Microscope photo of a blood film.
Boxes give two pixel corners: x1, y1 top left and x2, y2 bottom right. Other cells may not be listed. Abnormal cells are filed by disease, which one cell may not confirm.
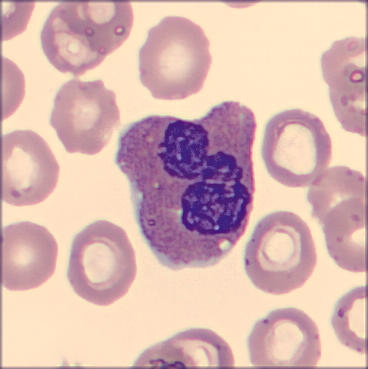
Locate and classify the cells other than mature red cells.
Eosinophil: x1=116 y1=104 x2=258 y2=271
Eosinophil: x1=117 y1=333 x2=238 y2=368